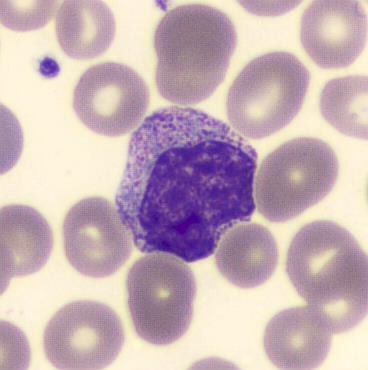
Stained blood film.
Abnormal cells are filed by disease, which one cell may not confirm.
Myelocyte.